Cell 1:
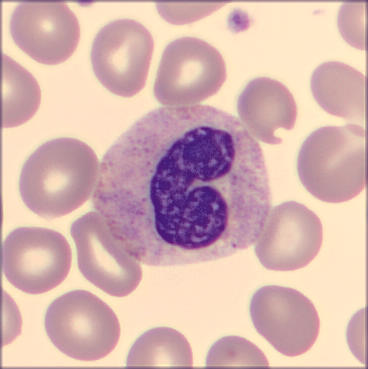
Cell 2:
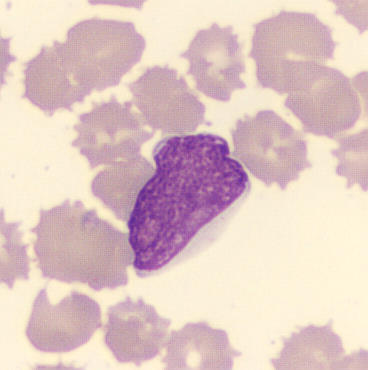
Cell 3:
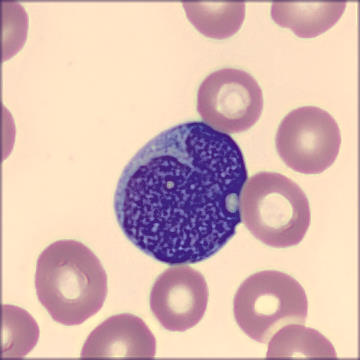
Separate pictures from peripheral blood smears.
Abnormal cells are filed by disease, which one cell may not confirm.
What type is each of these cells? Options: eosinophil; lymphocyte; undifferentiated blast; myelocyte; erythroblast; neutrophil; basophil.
Cell 1: neutrophil
Cell 2: undifferentiated blast
Cell 3: undifferentiated blast